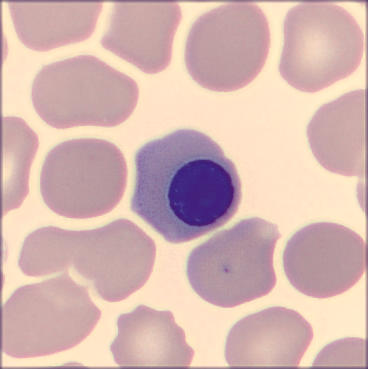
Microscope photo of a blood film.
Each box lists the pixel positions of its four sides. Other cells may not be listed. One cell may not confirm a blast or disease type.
Erythroblast: left=130, top=127, right=241, bottom=244